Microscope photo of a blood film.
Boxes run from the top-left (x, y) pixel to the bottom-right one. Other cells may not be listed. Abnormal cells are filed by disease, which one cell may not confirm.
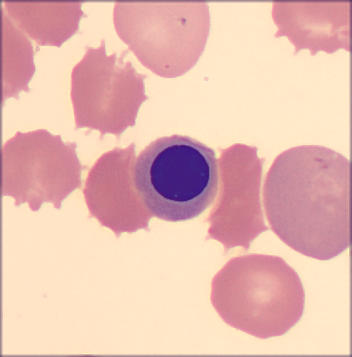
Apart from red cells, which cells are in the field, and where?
Erythroblast: (133, 131) to (220, 221)